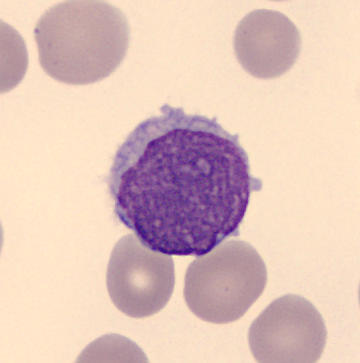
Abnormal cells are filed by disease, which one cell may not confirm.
Stained blood film.
This is a mantle cell lymphoma cell.